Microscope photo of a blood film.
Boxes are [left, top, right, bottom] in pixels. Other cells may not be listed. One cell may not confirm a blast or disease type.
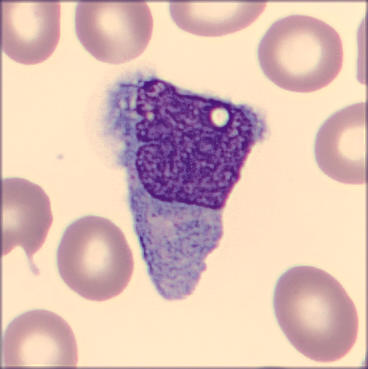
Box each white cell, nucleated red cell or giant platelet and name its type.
Monocyte: [92, 64, 266, 305]